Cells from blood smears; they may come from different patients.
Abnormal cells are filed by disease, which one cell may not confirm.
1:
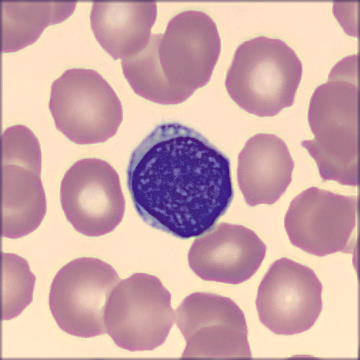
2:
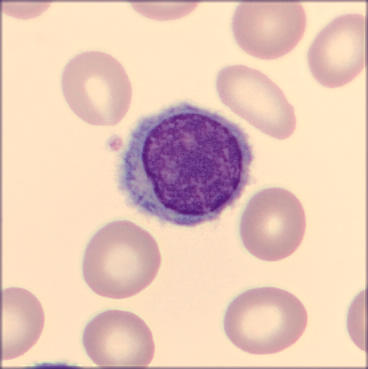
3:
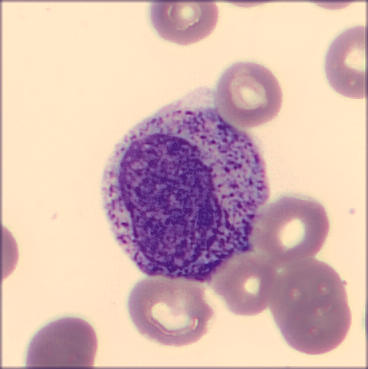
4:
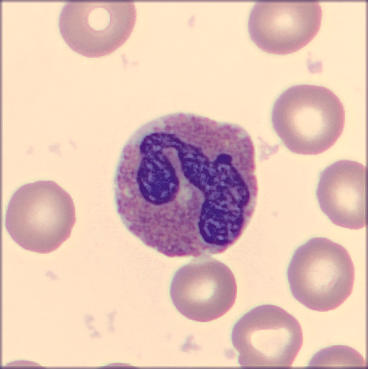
1: chronic lymphocytic leukemia cell
2: marginal zone lymphoma cell
3: myelocyte
4: eosinophil